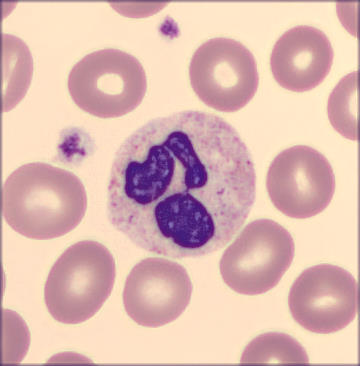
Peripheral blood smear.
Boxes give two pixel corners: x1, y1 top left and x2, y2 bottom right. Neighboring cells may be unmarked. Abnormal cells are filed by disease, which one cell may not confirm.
x1=105 y1=109 x2=256 y2=260: neutrophil